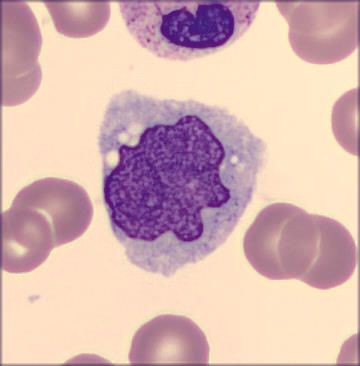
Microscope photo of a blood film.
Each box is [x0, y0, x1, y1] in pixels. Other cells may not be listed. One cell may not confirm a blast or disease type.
[95, 93, 264, 276]: monocyte